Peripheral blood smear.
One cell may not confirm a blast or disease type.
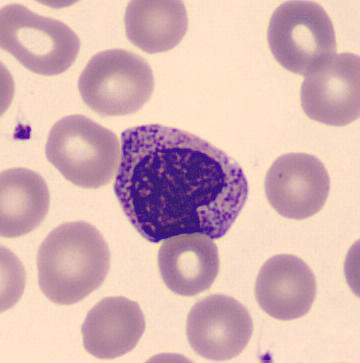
Cell type: metamyelocyte.